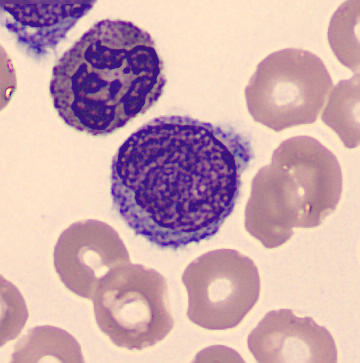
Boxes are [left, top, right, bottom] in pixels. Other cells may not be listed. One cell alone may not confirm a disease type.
Stained blood film.
Monoblast: [107, 110, 251, 250]